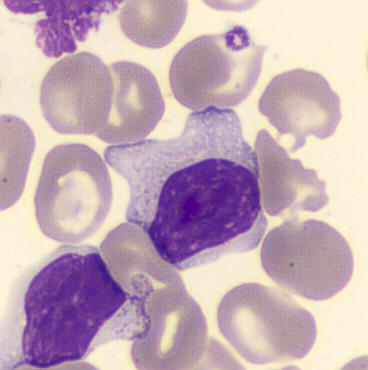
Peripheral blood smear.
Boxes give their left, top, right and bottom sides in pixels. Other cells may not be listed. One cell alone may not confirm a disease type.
Lymphocyte: left=4, top=241, right=136, bottom=368
Hyperbasophilic/activated lymphocyte: left=112, top=98, right=257, bottom=264